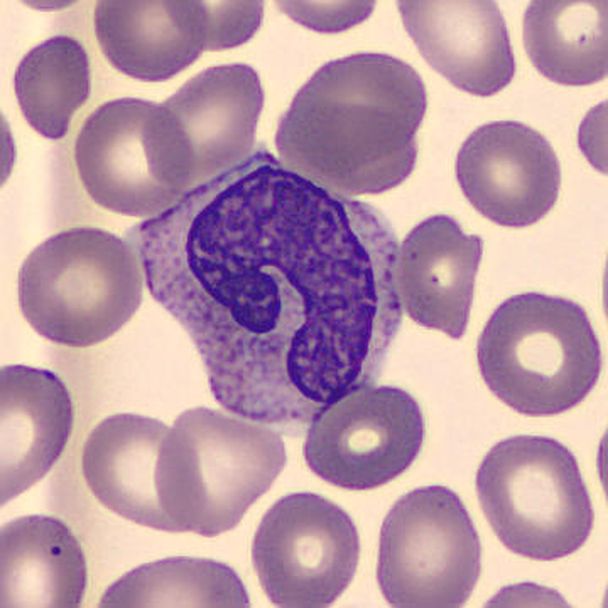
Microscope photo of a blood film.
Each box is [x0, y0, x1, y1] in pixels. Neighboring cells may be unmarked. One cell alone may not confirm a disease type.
[136, 145, 408, 434]: metamyelocyte